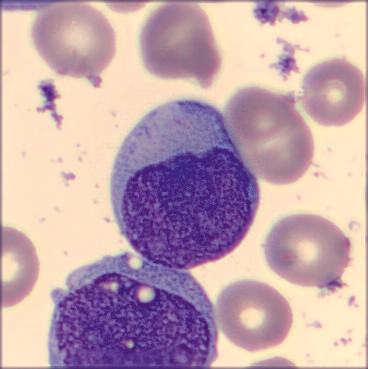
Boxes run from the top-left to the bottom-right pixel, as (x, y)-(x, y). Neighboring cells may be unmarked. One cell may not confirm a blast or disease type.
Blood smear, cell morphology.
(44, 254)-(199, 369): monoblast
(107, 100)-(261, 271): monoblast